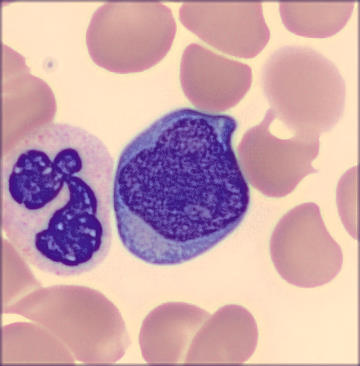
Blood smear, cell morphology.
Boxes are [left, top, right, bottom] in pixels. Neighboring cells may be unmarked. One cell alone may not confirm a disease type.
Neutrophil: [0, 122, 108, 277]
Undifferentiated blast: [110, 106, 251, 266]